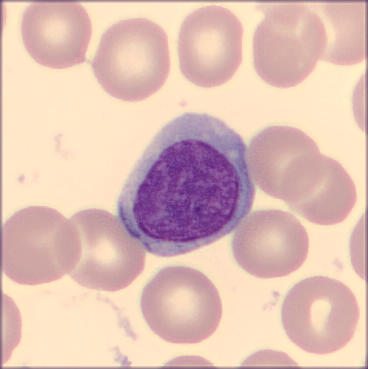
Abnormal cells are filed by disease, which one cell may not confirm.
Peripheral blood smear.
This is a lymphocyte.